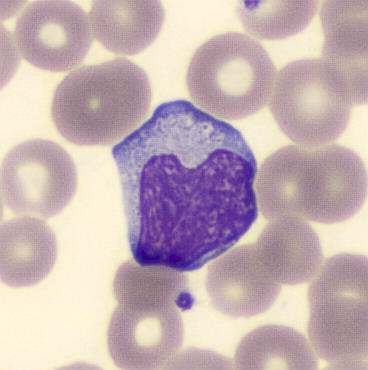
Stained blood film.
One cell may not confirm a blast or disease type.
Cell type: hyperbasophilic/activated lymphocyte.